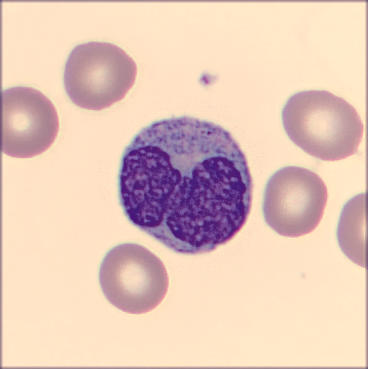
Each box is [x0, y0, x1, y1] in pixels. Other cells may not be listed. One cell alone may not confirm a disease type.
Microscope photo of a blood film.
Monocyte: [115, 114, 255, 258]